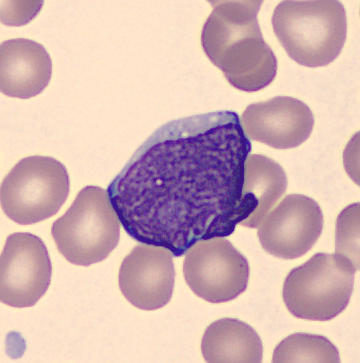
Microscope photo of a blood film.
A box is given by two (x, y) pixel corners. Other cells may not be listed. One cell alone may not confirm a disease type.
(105, 111)-(252, 257): lymphoblast